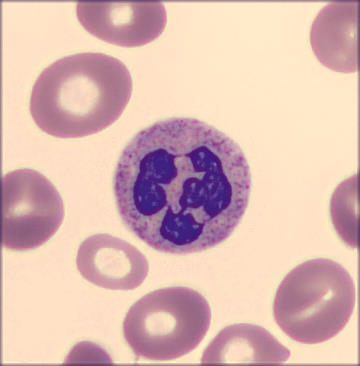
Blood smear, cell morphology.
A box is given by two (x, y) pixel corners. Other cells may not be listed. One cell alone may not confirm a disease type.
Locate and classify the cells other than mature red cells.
Neutrophil: (111, 115)-(253, 258)